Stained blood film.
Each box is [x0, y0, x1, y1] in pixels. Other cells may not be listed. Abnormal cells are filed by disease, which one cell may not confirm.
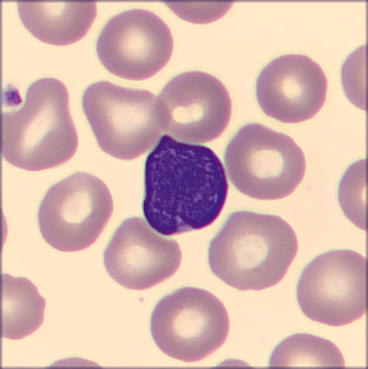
[139, 133, 227, 235]: follicular lymphoma cell